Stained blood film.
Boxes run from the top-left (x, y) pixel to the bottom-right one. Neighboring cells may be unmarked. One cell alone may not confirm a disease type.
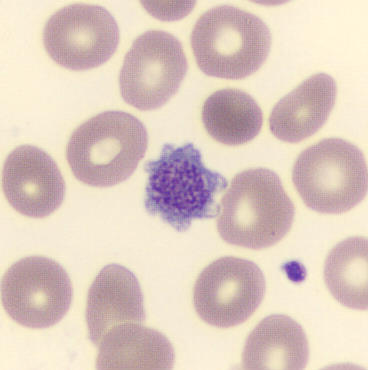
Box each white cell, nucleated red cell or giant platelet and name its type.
Giant platelet: (139, 140) to (228, 232)